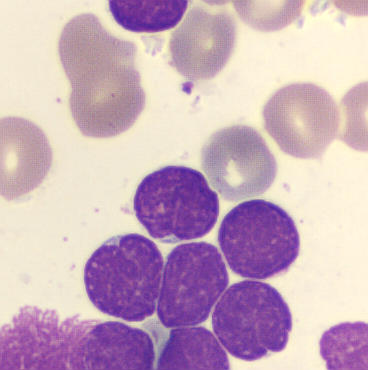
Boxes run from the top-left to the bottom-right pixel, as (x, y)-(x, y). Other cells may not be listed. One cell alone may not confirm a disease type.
Microscope photo of a blood film.
(81, 231)-(163, 320): follicular lymphoma cell
(131, 162)-(219, 243): follicular lymphoma cell
(199, 269)-(298, 356): follicular lymphoma cell
(216, 194)-(306, 274): follicular lymphoma cell
4 cells are marked: follicular lymphoma cell (4).